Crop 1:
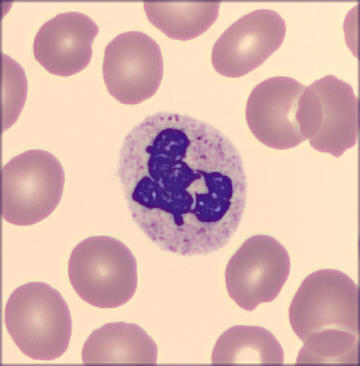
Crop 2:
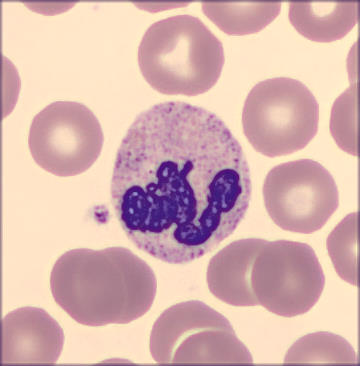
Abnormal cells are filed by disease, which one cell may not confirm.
Cells from blood smears; they may come from different patients.
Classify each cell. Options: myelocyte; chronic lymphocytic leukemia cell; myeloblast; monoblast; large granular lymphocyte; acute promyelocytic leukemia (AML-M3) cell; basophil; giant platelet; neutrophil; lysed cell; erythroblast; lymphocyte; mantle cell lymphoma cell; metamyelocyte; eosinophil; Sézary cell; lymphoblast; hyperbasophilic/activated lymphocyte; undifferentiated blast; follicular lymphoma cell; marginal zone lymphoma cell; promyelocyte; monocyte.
Crop 1: neutrophil
Crop 2: neutrophil